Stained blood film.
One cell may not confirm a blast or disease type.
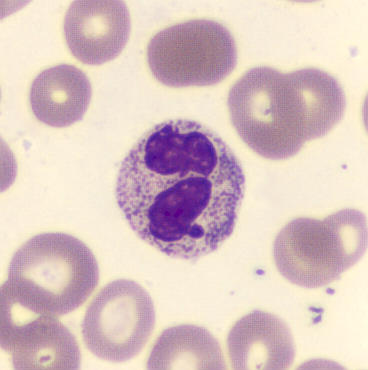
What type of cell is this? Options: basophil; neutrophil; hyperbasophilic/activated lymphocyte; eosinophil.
Neutrophil.